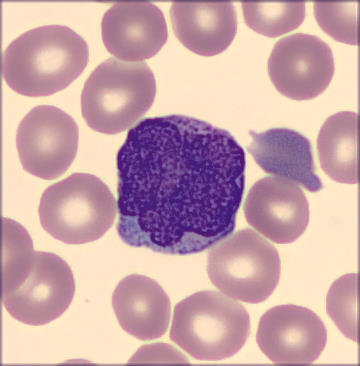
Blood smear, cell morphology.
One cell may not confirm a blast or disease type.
This is an acute promyelocytic leukemia (AML-M3) cell.